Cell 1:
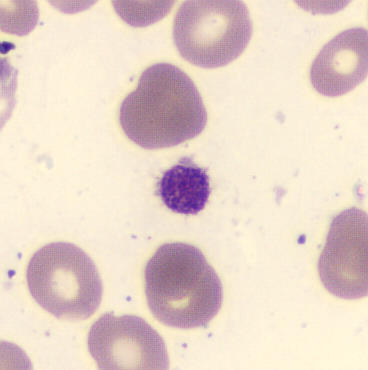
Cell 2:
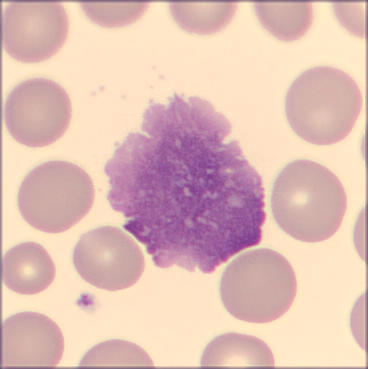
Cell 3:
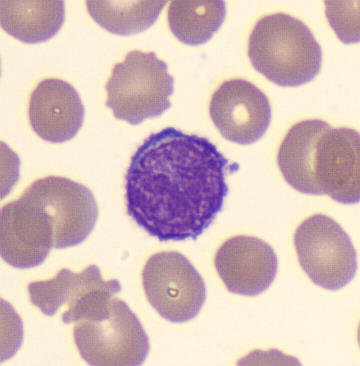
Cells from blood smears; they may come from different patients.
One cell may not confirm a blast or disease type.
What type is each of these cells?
Cell 1: giant platelet
Cell 2: lysed cell
Cell 3: lymphocyte